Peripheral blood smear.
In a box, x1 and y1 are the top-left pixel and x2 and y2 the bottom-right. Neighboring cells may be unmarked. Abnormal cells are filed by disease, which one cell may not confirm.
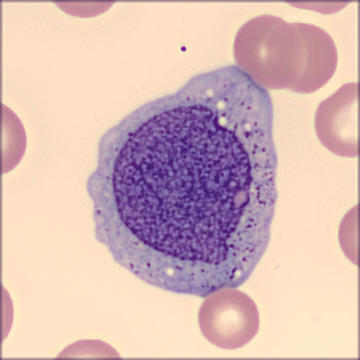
x1=89 y1=59 x2=281 y2=302: monoblast